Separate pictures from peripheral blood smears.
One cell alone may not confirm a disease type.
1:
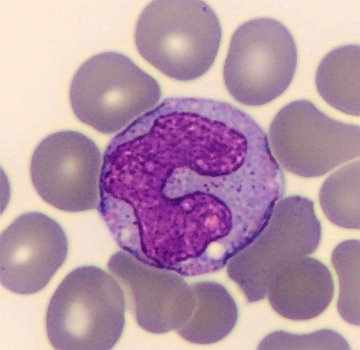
Monocyte.
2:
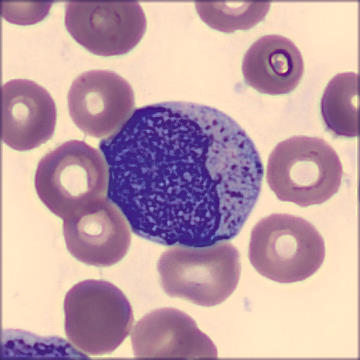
Acute promyelocytic leukemia (AML-M3) cell.